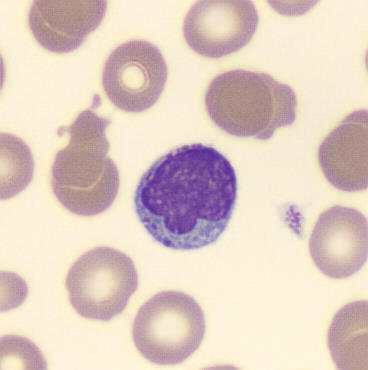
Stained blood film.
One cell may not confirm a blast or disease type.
This is a large granular lymphocyte.